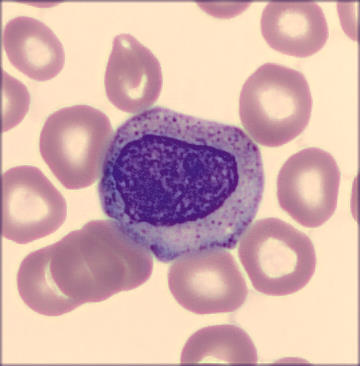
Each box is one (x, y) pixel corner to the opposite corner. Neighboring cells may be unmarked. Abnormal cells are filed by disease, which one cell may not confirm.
Peripheral blood smear.
Myelocyte: (96, 106) to (265, 262)